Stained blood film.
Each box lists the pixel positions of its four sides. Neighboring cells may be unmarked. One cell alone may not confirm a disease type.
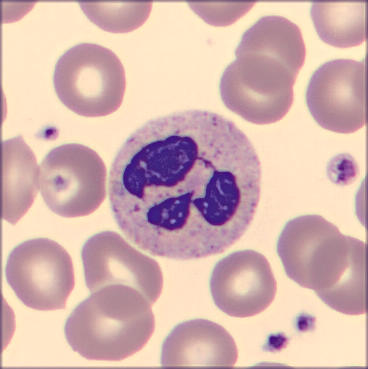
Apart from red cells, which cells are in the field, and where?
Neutrophil: left=108, top=106, right=262, bottom=259